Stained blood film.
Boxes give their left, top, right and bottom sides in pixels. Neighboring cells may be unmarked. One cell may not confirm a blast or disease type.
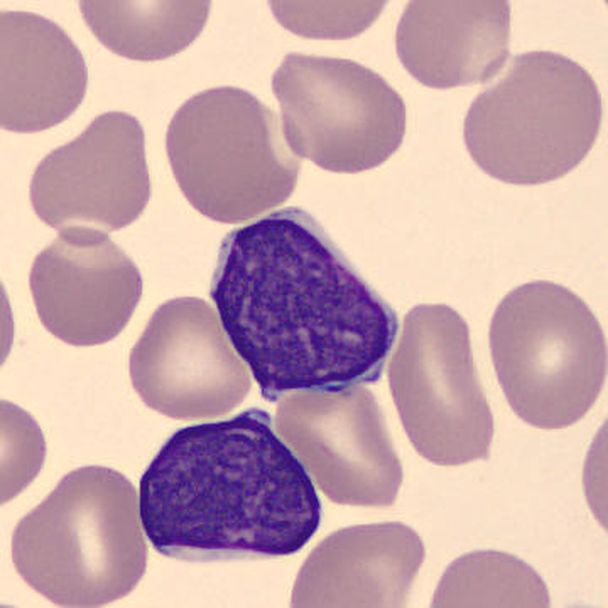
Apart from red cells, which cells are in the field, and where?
Chronic lymphocytic leukemia cell: left=137, top=409, right=321, bottom=565
Chronic lymphocytic leukemia cell: left=210, top=205, right=397, bottom=404